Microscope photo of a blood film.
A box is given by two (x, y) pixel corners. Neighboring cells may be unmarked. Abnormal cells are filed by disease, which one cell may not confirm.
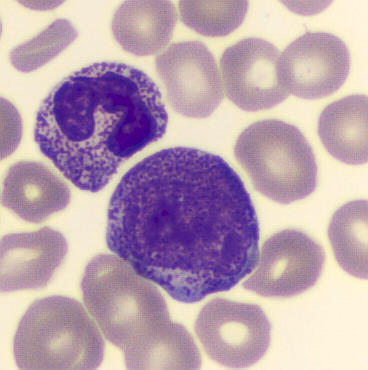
Promyelocyte: (103, 144)-(260, 303)